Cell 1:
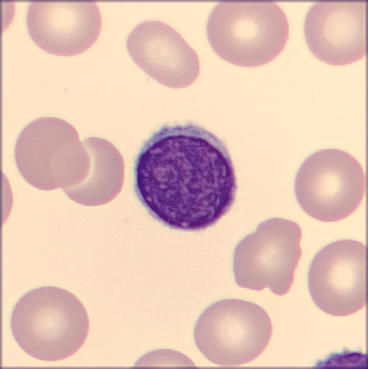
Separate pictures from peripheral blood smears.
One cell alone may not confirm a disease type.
Marginal zone lymphoma cell.
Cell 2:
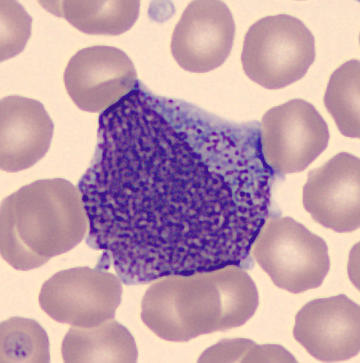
Promyelocyte.
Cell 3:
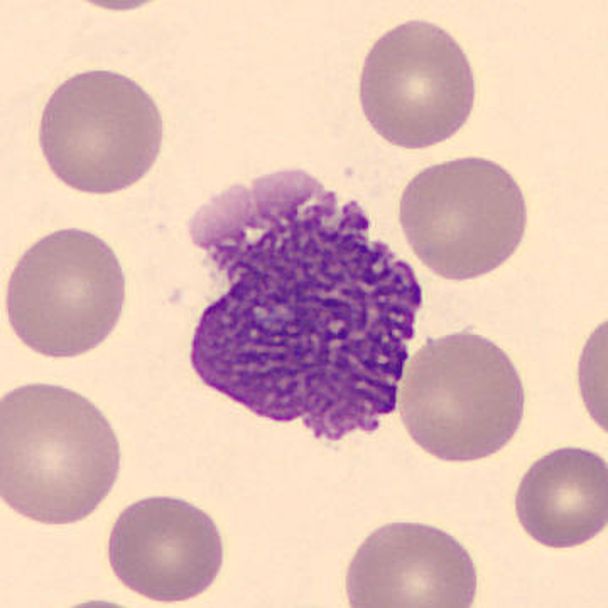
Lysed cell.
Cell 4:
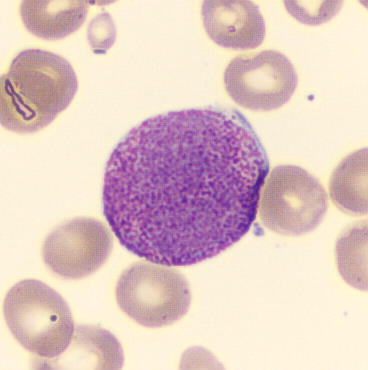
Acute promyelocytic leukemia (AML-M3) cell.
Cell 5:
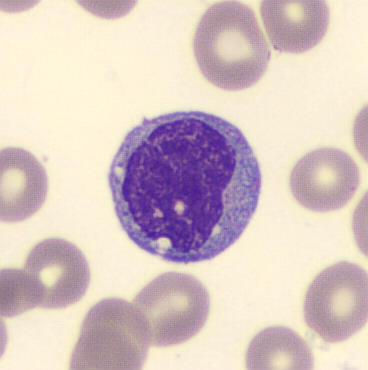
Monocyte.
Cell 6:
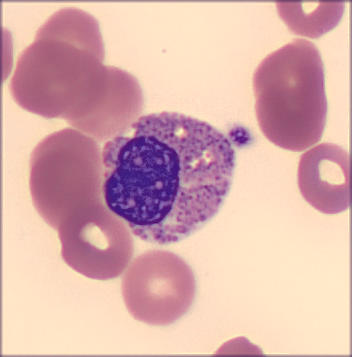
Eosinophil.